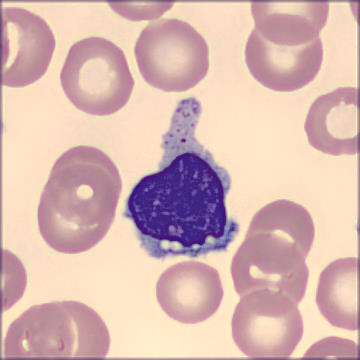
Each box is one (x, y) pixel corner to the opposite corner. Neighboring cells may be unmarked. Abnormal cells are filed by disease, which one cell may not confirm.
Microscope photo of a blood film.
Large granular lymphocyte: (124, 135) to (235, 260)